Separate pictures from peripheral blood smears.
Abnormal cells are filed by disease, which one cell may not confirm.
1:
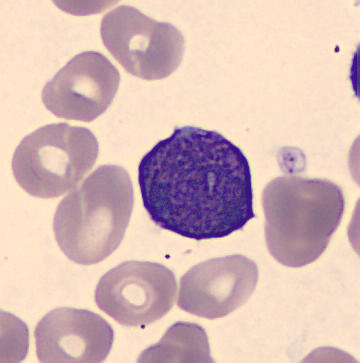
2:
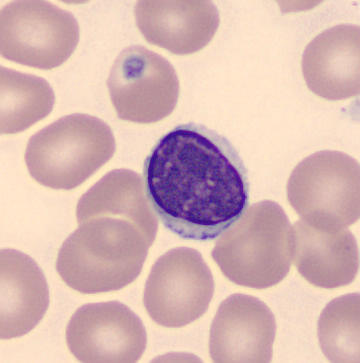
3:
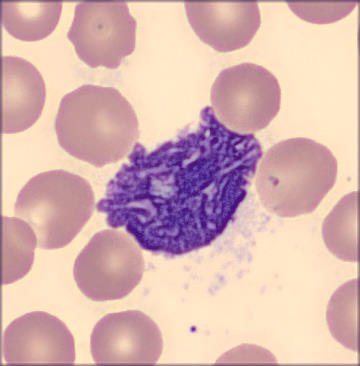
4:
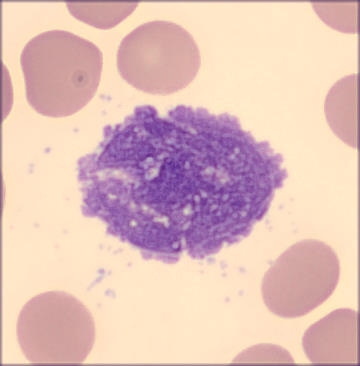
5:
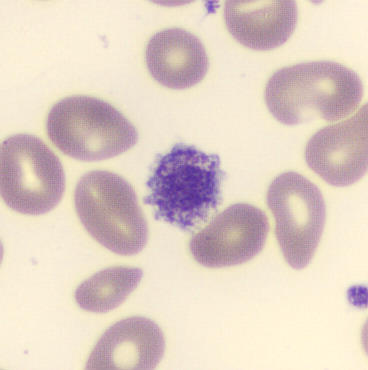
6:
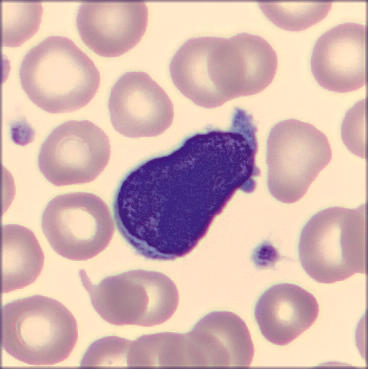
1: acute promyelocytic leukemia (AML-M3) cell
2: chronic lymphocytic leukemia cell
3: lysed cell
4: lysed cell
5: giant platelet
6: Sézary cell